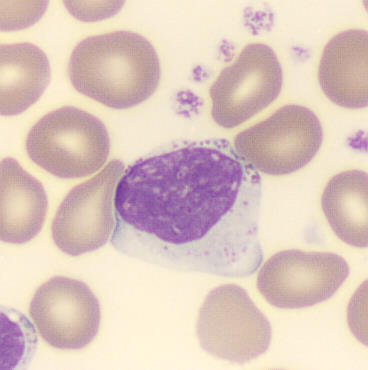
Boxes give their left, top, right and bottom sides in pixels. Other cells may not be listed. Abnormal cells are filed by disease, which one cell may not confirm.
Microscope photo of a blood film.
Large granular lymphocyte: left=0, top=301, right=40, bottom=369
Large granular lymphocyte: left=105, top=135, right=262, bottom=279